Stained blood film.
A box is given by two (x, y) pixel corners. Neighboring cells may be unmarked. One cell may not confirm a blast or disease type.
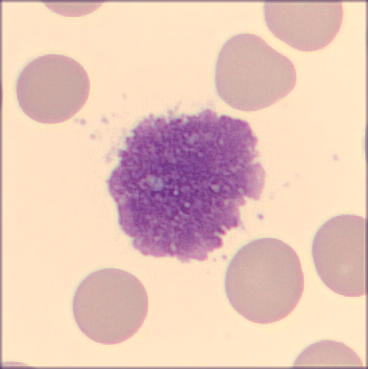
(106, 109)-(262, 263): lysed cell